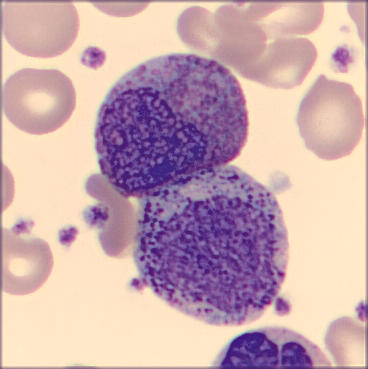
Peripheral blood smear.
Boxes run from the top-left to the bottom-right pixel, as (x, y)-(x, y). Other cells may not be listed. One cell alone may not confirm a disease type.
Myelocyte: (91, 50)-(250, 194)
Promyelocyte: (131, 163)-(291, 329)